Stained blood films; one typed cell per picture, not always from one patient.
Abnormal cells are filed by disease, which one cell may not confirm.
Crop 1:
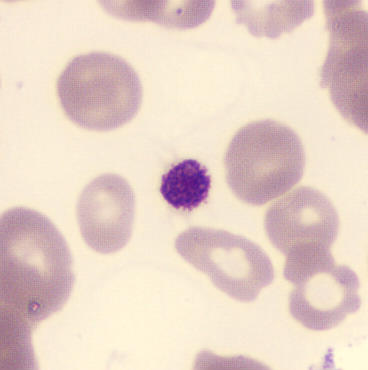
Giant platelet.
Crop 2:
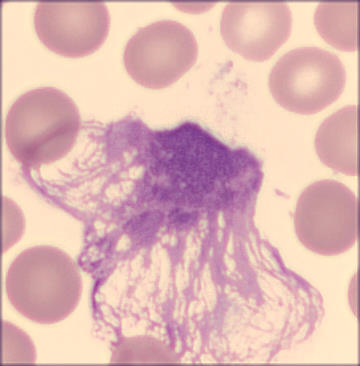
Lysed cell.
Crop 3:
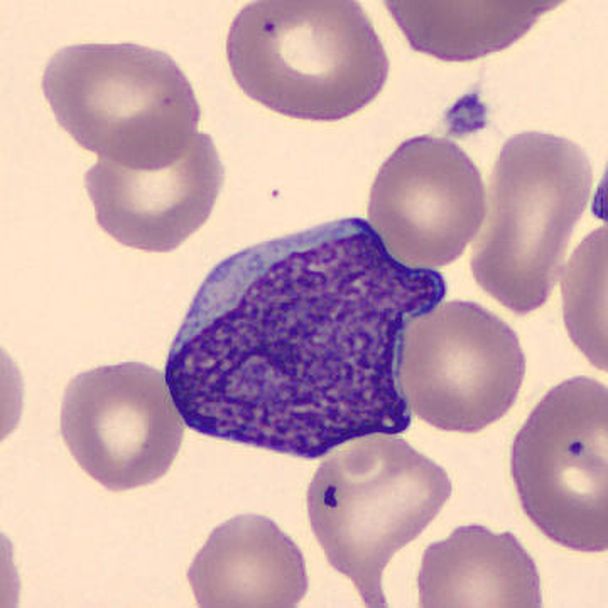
Myeloblast.
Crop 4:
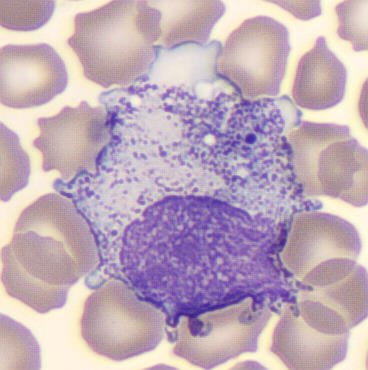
Myelocyte.